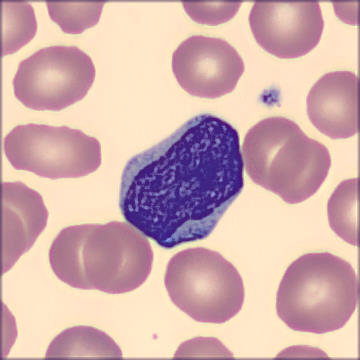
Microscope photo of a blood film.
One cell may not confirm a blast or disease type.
Cell type: chronic lymphocytic leukemia cell.